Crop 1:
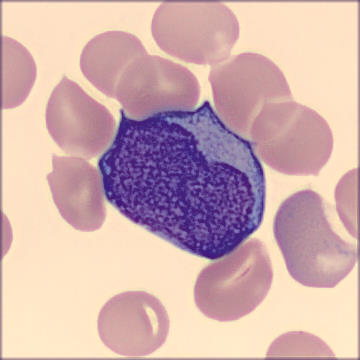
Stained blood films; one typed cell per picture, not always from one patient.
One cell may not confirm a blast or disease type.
Myeloblast.
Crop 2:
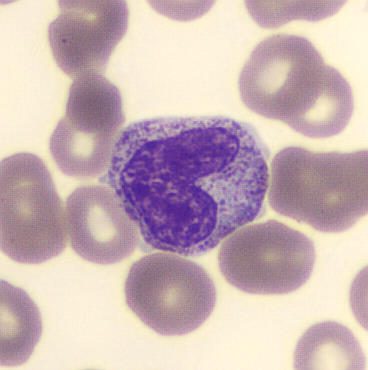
Metamyelocyte.
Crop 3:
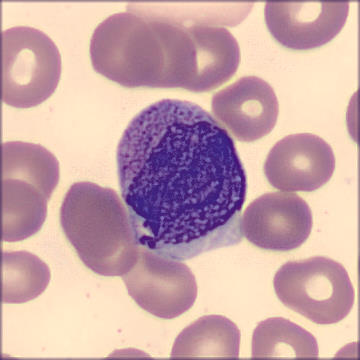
Acute promyelocytic leukemia (AML-M3) cell.
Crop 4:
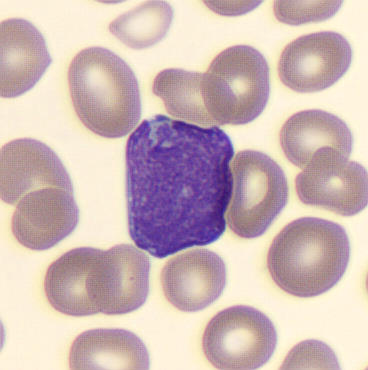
Undifferentiated blast.
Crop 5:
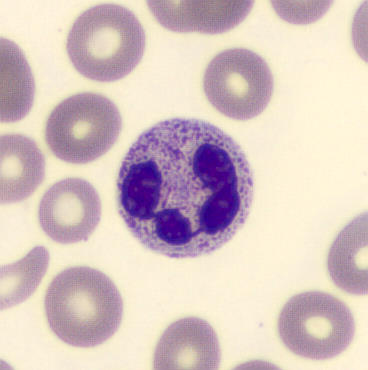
Neutrophil.
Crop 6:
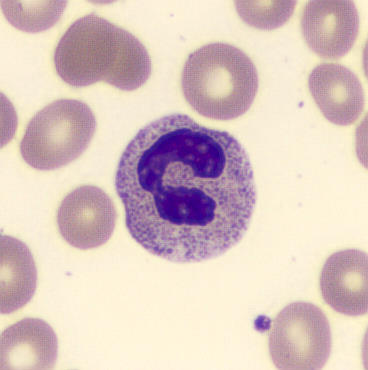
Neutrophil.